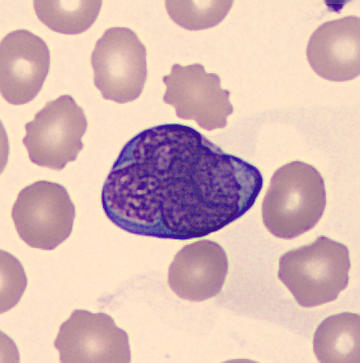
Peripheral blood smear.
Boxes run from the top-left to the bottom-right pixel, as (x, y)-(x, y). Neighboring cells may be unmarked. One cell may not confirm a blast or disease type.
(99, 106)-(259, 226): myeloblast